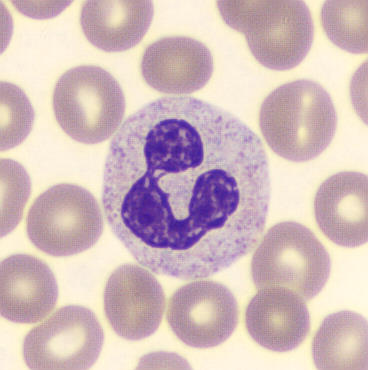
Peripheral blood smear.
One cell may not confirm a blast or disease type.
Classified as a neutrophil.